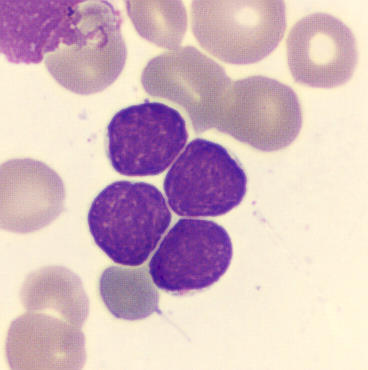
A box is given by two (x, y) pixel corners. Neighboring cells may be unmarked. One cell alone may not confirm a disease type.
Blood smear, cell morphology.
5 cells are marked: follicular lymphoma cell (4) and giant platelet (1).
Giant platelet: (0, 0)-(74, 72)
Follicular lymphoma cell: (77, 175)-(169, 272)
Follicular lymphoma cell: (104, 98)-(187, 176)
Follicular lymphoma cell: (149, 215)-(234, 295)
Follicular lymphoma cell: (162, 137)-(248, 218)